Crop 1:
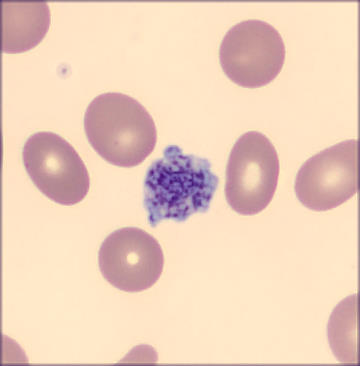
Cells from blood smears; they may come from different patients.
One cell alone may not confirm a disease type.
Giant platelet.
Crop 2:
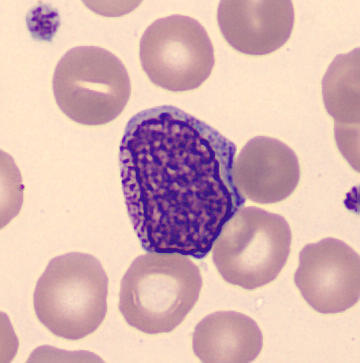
Myelocyte.